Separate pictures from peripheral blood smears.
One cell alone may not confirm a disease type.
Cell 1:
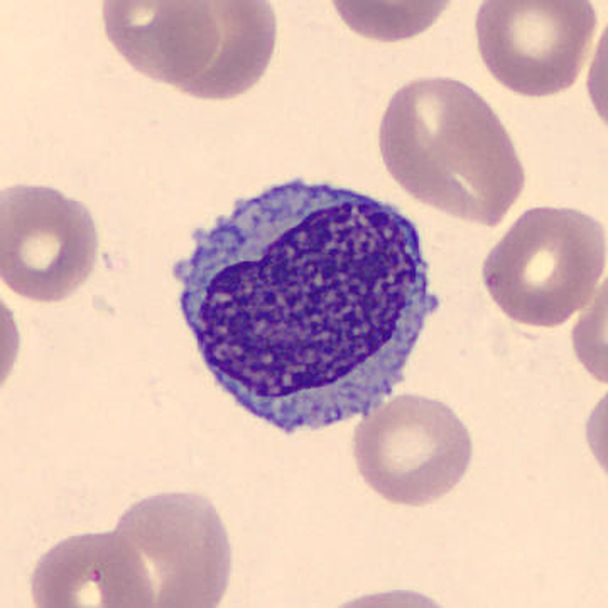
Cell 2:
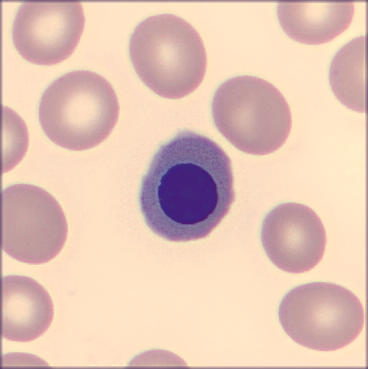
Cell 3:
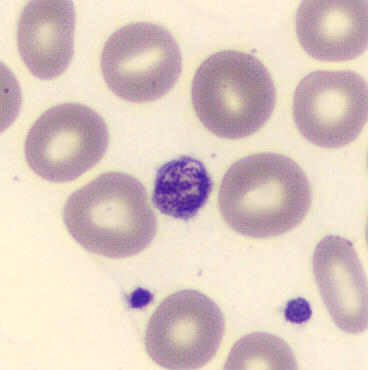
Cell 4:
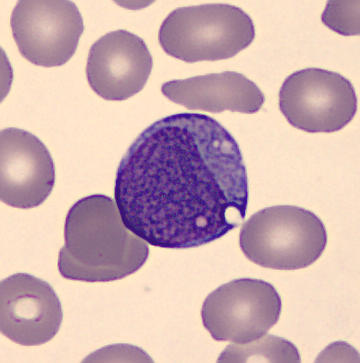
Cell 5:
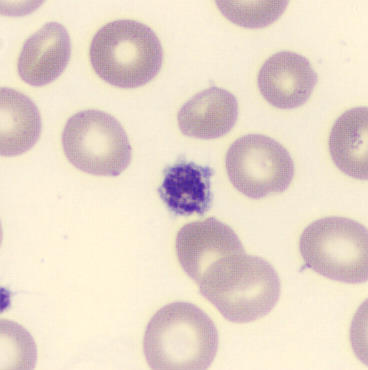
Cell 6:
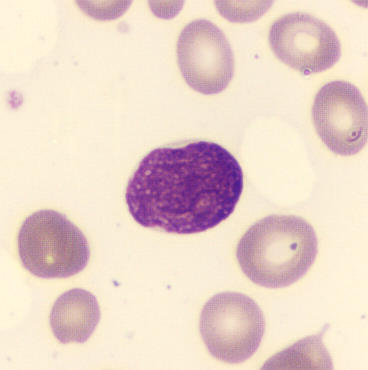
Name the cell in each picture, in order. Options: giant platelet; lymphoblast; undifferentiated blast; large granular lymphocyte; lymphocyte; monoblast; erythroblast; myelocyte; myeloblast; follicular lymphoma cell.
Cell 1: monoblast
Cell 2: erythroblast
Cell 3: giant platelet
Cell 4: myeloblast
Cell 5: giant platelet
Cell 6: lymphoblast